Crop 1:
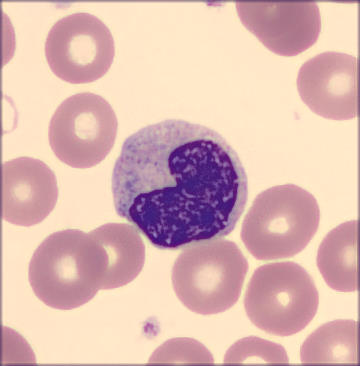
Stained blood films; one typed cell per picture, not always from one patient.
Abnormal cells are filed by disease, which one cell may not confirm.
Metamyelocyte.
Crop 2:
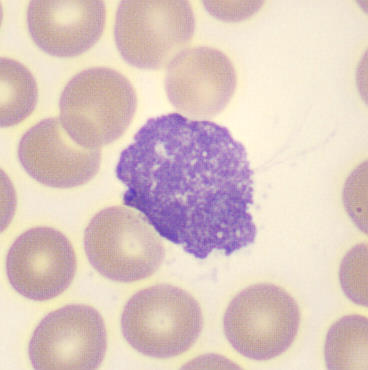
Lysed cell.
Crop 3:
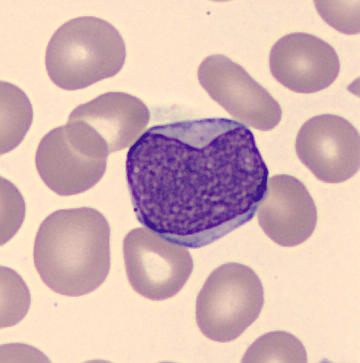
Mantle cell lymphoma cell.
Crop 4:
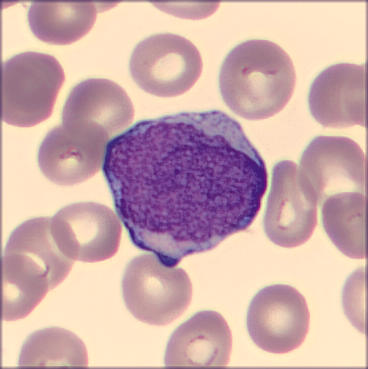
Acute promyelocytic leukemia (AML-M3) cell.